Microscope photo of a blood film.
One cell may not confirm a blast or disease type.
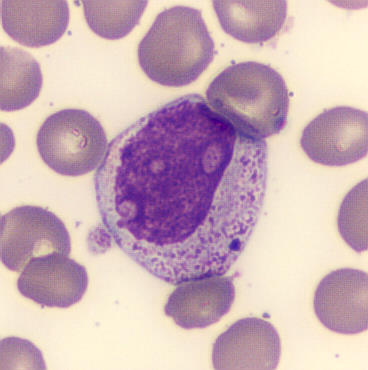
The cell is a monoblast.